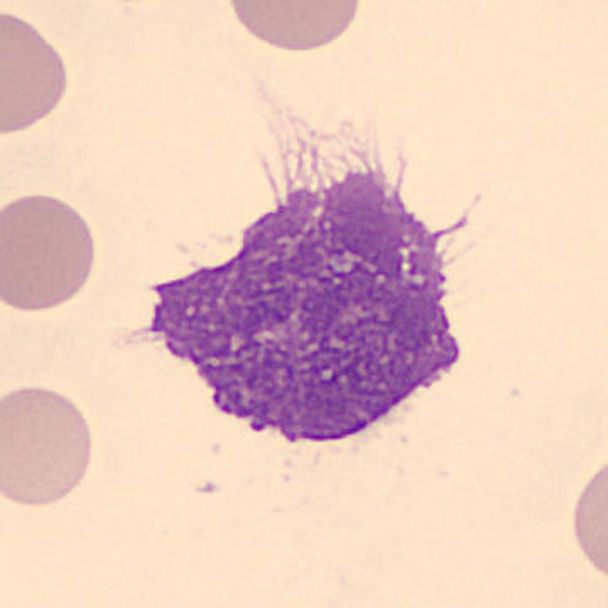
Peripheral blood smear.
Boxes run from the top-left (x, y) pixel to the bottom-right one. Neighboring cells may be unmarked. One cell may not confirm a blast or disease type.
(150, 193) to (450, 443): lysed cell